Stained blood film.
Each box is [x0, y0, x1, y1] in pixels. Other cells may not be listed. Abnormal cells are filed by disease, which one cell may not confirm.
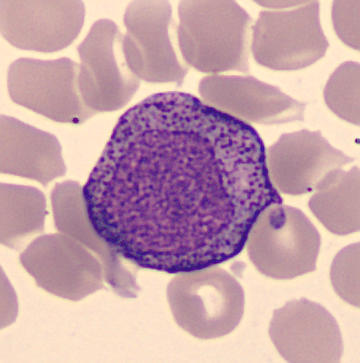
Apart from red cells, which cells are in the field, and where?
Promyelocyte: [81, 88, 273, 275]